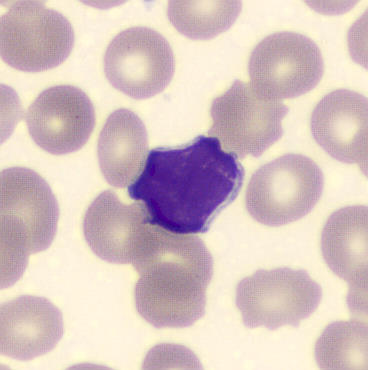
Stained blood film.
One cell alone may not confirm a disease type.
This is a chronic lymphocytic leukemia cell.